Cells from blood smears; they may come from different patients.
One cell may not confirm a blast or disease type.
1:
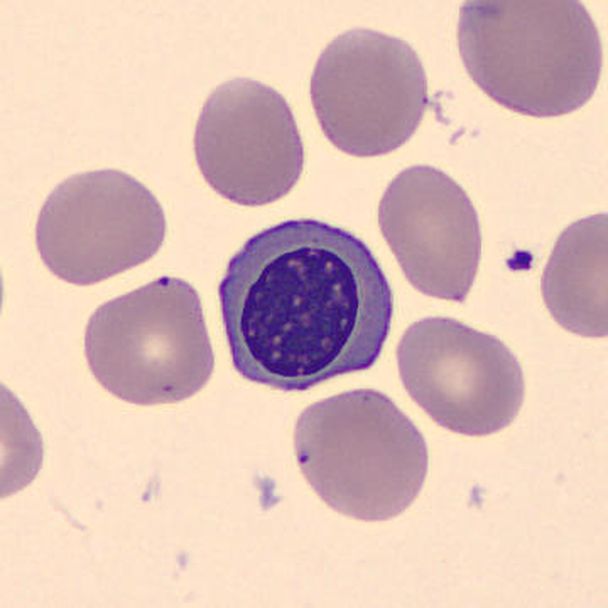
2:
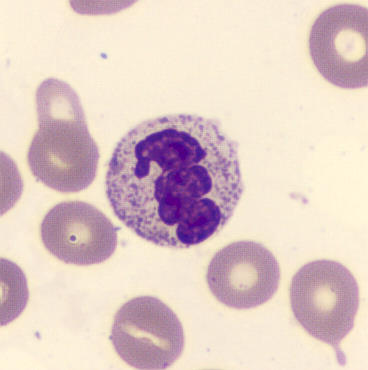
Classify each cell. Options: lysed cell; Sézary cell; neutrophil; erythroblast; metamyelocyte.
1: erythroblast
2: neutrophil